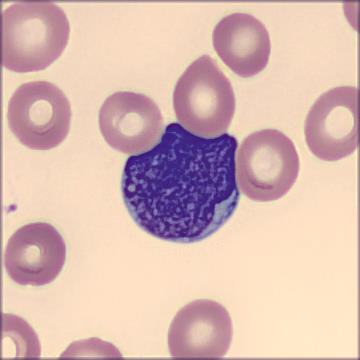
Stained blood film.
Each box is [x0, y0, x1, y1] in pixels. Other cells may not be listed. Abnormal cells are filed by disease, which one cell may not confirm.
Undifferentiated blast: [120, 120, 241, 245]